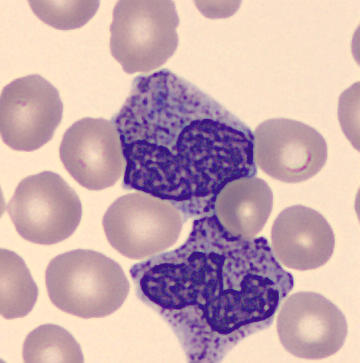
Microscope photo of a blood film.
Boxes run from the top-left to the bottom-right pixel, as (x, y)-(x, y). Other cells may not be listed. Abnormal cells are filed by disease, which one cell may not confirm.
Metamyelocyte: (111, 67)-(255, 218)